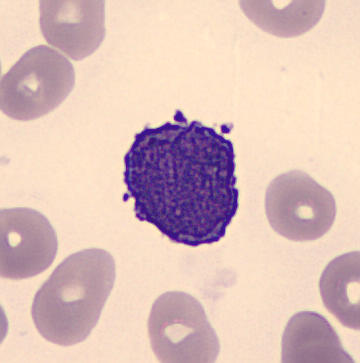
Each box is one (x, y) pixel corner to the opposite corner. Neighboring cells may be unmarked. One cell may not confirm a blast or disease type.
Peripheral blood smear.
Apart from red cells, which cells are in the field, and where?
Acute promyelocytic leukemia (AML-M3) cell: (122, 110) to (239, 247)